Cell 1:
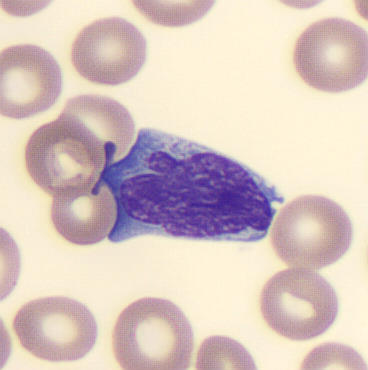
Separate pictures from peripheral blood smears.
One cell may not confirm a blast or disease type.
Hyperbasophilic/activated lymphocyte.
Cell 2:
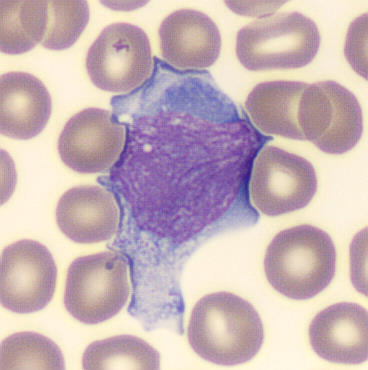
Hyperbasophilic/activated lymphocyte.